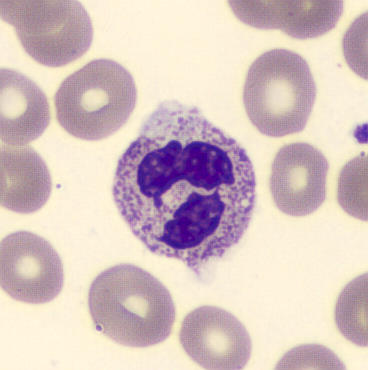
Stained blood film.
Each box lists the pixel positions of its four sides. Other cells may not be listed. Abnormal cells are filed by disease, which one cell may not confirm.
Neutrophil: left=110, top=101, right=259, bottom=281